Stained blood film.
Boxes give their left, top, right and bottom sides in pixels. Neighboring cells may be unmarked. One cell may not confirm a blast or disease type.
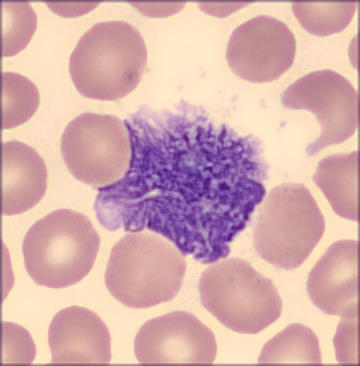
Lysed cell: left=92, top=98, right=265, bottom=264